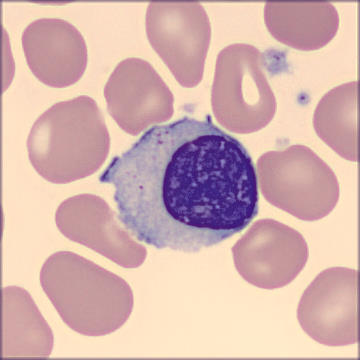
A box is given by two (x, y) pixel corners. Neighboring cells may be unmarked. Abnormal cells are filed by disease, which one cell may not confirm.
Microscope photo of a blood film.
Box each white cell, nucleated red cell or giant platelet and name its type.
Large granular lymphocyte: (107, 115)-(259, 254)